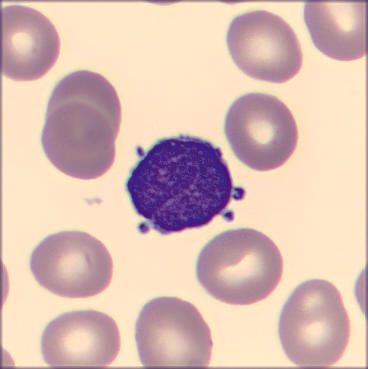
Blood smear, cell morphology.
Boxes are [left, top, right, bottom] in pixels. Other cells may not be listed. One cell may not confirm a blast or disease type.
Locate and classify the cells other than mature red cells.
Lymphoblast: [124, 132, 233, 236]